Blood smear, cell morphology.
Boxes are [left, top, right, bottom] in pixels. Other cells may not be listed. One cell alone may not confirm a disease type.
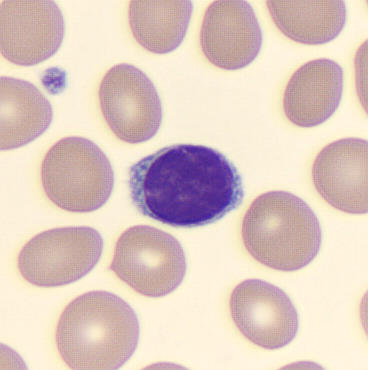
Chronic lymphocytic leukemia cell: [126, 138, 245, 230]